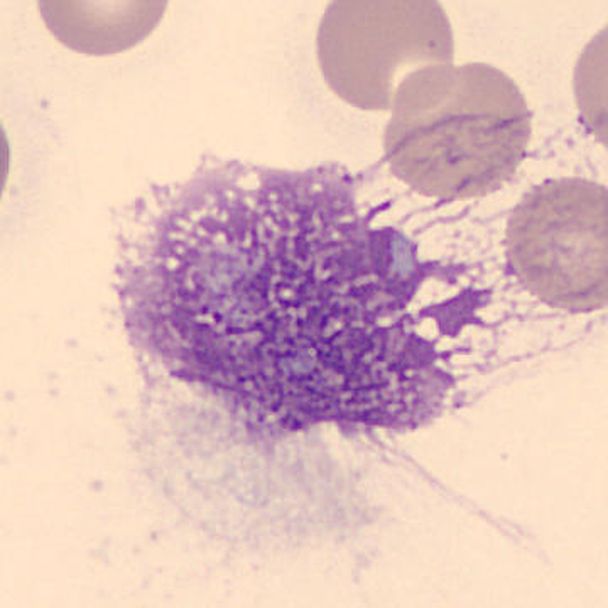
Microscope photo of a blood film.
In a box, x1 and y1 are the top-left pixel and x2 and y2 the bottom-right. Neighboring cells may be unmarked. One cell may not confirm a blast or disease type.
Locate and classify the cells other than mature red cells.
Lysed cell: x1=113 y1=146 x2=578 y2=502